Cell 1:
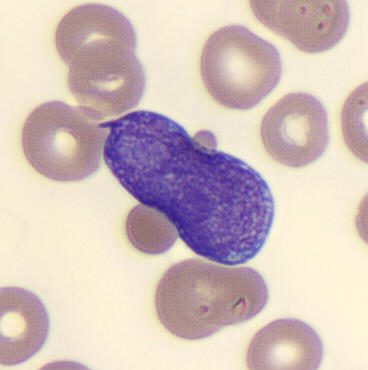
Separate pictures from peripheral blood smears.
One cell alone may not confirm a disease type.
Myeloblast.
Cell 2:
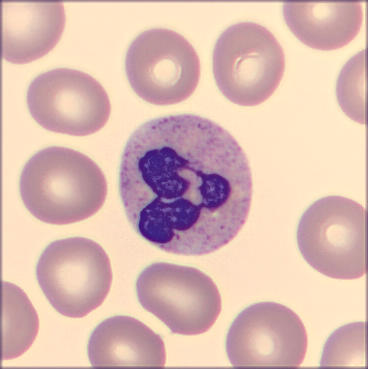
Neutrophil.
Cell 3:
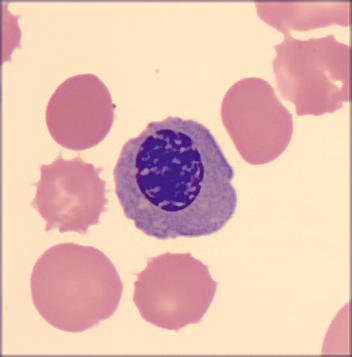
Erythroblast.